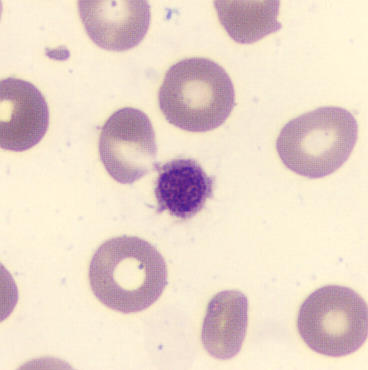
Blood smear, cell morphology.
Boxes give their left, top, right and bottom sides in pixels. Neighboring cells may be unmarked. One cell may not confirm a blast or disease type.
left=151, top=156, right=213, bottom=221: giant platelet